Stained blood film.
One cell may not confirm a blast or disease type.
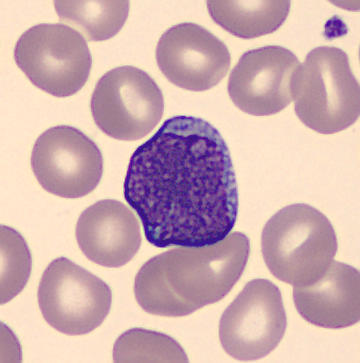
Classified as a lymphoblast.